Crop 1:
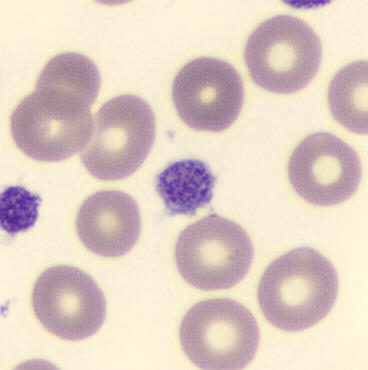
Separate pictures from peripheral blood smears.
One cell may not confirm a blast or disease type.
Giant platelet.
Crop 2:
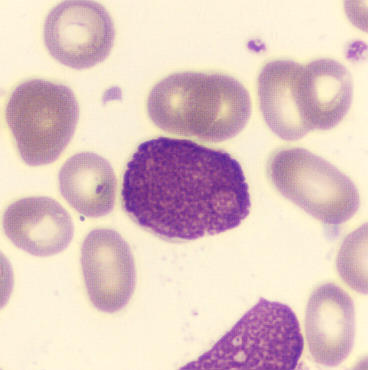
Lymphoblast.
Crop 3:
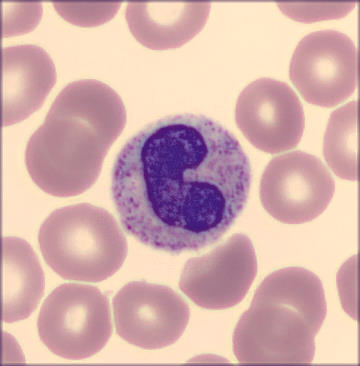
Neutrophil.
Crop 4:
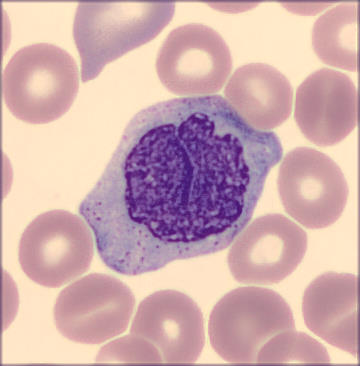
Monocyte.